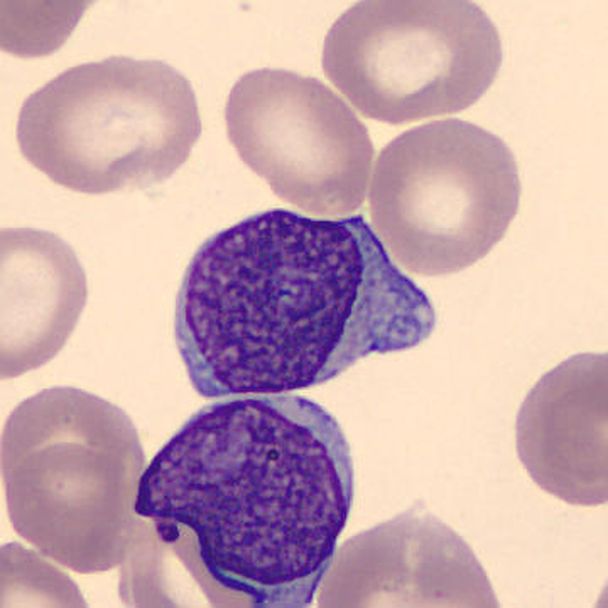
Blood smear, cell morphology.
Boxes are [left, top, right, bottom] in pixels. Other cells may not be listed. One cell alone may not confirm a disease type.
[119, 392, 358, 608]: myeloblast
[170, 203, 430, 402]: myeloblast